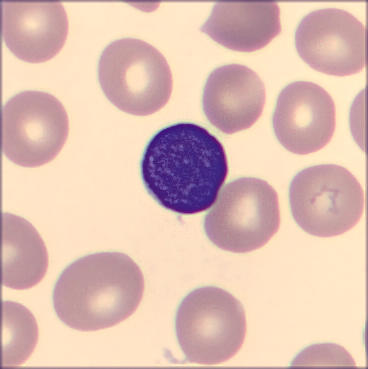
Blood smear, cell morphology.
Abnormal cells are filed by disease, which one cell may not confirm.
Cell type: follicular lymphoma cell.